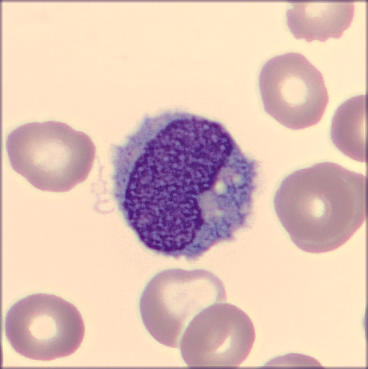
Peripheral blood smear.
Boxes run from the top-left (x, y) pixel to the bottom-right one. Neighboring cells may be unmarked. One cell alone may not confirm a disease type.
Monocyte: (108, 106) to (257, 259)